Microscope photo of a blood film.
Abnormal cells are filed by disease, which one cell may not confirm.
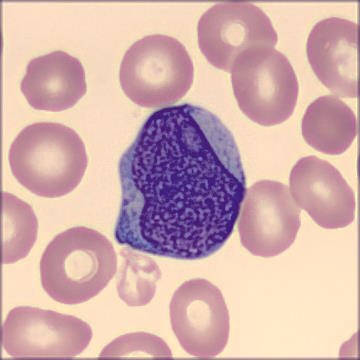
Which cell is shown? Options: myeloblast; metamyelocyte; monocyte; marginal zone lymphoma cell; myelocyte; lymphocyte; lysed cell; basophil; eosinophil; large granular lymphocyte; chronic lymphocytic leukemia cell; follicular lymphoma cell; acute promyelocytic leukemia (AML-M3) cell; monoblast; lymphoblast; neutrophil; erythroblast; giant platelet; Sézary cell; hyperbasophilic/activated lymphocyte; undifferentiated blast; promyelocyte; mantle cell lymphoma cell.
Undifferentiated blast.